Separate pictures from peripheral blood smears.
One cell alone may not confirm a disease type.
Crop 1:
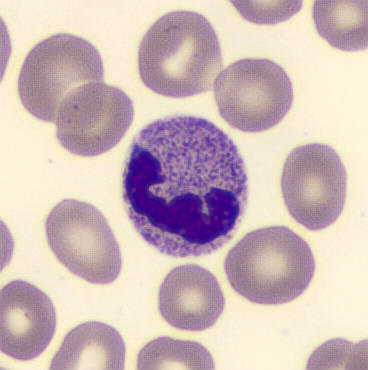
Neutrophil.
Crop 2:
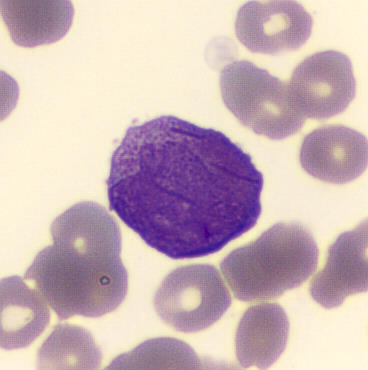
Acute promyelocytic leukemia (AML-M3) cell.
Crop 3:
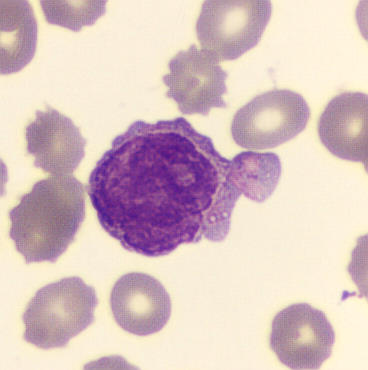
Acute promyelocytic leukemia (AML-M3) cell.